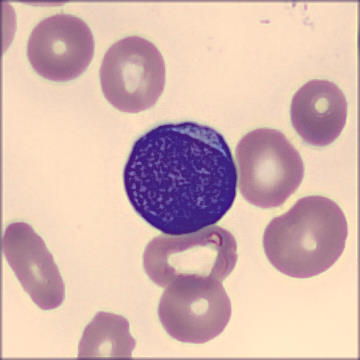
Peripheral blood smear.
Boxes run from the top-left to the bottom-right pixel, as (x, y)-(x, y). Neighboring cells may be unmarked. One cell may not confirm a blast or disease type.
Undifferentiated blast: (123, 119)-(239, 236)